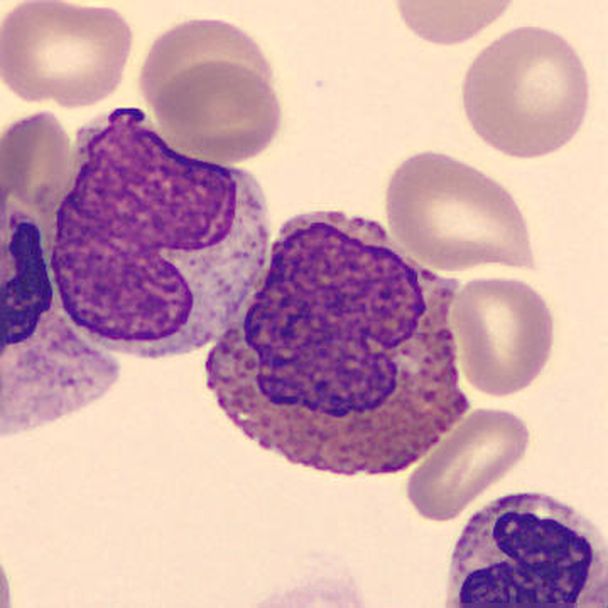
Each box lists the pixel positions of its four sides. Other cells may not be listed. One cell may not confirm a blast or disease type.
Microscope photo of a blood film.
Eosinophil: left=202, top=208, right=464, bottom=477